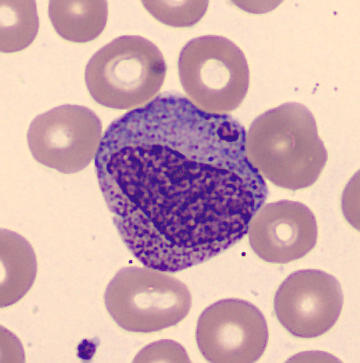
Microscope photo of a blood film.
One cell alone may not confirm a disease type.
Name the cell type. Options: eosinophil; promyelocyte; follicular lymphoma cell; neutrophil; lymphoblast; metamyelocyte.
Promyelocyte.